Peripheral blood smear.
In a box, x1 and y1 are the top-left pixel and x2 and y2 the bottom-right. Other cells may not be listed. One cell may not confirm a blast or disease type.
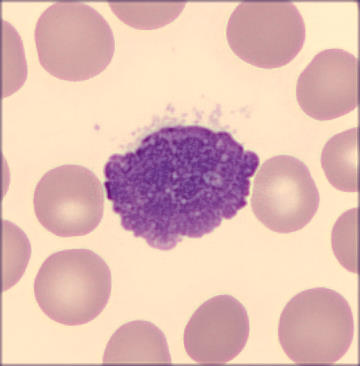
x1=101 y1=100 x2=258 y2=252: lysed cell